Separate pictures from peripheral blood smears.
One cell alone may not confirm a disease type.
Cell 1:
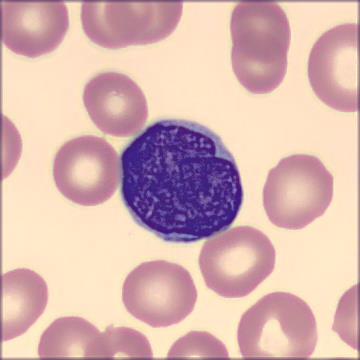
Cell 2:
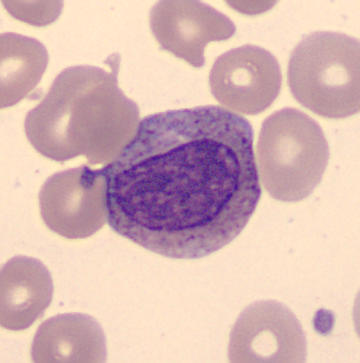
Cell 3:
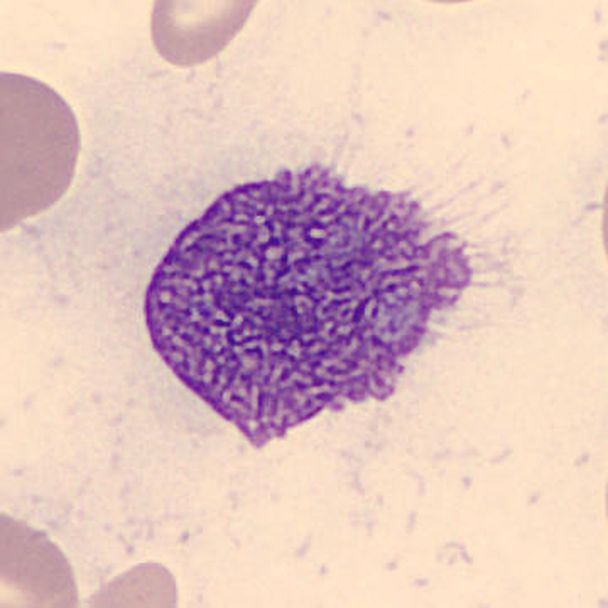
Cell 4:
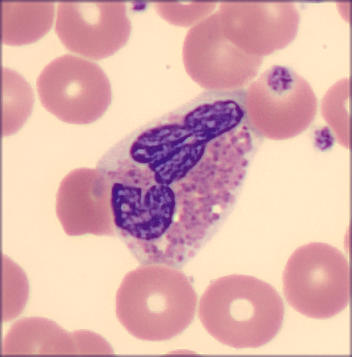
Cell 1: undifferentiated blast
Cell 2: myelocyte
Cell 3: lysed cell
Cell 4: eosinophil